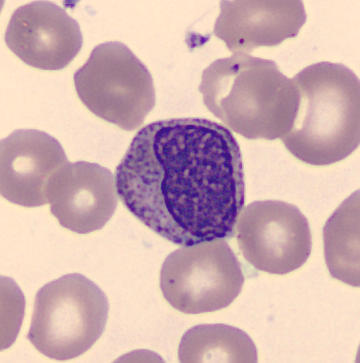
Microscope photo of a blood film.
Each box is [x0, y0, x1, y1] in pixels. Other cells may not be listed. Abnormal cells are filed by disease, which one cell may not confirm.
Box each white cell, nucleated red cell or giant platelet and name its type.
Myelocyte: [115, 115, 247, 246]